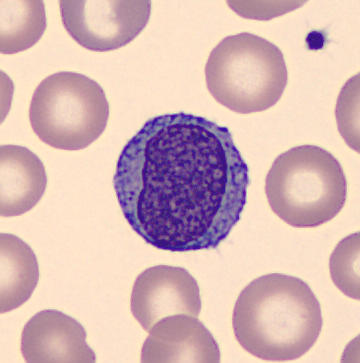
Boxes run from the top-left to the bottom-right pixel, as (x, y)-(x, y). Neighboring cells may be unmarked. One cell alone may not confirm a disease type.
Stained blood film.
Myelocyte: (112, 108)-(250, 254)